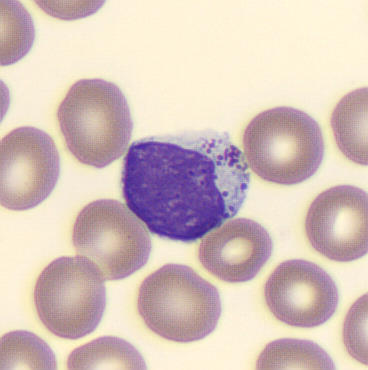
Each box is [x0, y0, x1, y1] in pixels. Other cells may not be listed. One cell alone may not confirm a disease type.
Blood smear, cell morphology.
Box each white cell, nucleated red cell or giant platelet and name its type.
Large granular lymphocyte: [120, 125, 251, 243]